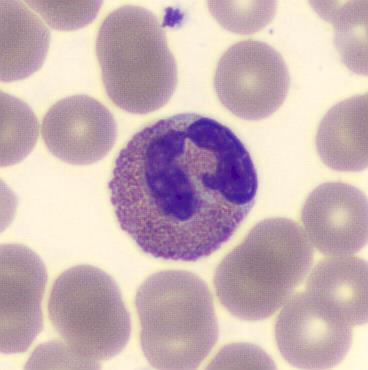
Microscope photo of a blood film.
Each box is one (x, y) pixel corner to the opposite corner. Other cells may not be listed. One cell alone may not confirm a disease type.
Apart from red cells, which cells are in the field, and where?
Eosinophil: (105, 111) to (259, 263)